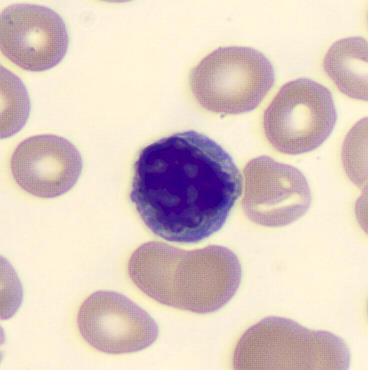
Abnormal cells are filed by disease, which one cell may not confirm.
Blood smear, cell morphology.
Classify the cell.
Erythroblast.